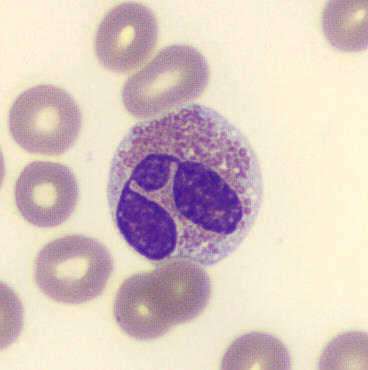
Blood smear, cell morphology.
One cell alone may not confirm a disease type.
Cell type: eosinophil.